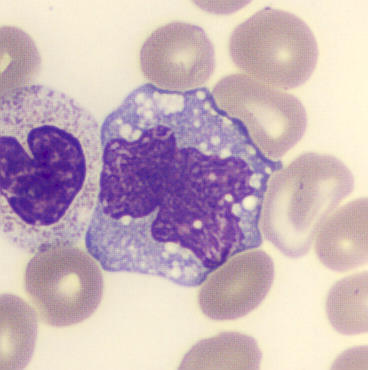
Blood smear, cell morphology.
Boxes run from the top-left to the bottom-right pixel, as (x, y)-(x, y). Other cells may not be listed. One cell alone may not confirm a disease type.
(82, 73)-(274, 290): monocyte